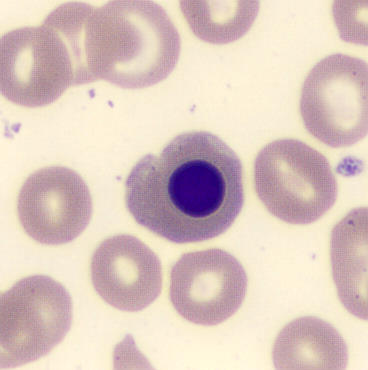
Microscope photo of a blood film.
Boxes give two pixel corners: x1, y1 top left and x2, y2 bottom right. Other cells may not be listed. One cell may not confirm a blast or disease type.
x1=127 y1=130 x2=246 y2=246: erythroblast